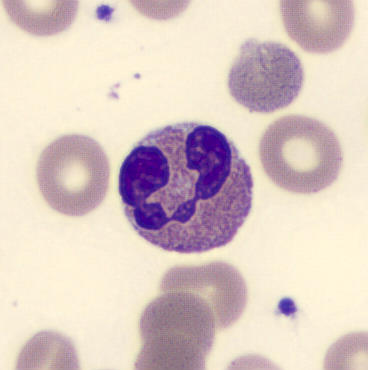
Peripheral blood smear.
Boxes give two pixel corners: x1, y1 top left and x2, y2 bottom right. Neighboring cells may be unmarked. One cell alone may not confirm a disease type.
Eosinophil: x1=114 y1=117 x2=256 y2=258